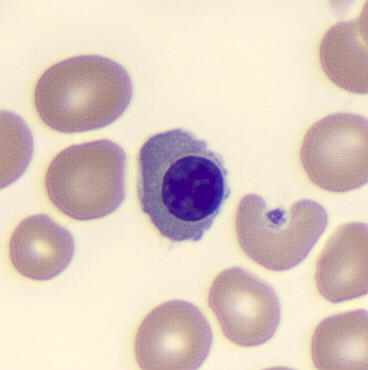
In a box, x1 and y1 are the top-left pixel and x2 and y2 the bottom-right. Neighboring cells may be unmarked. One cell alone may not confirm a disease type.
Microscope photo of a blood film.
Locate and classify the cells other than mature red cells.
Erythroblast: x1=134 y1=126 x2=231 y2=244